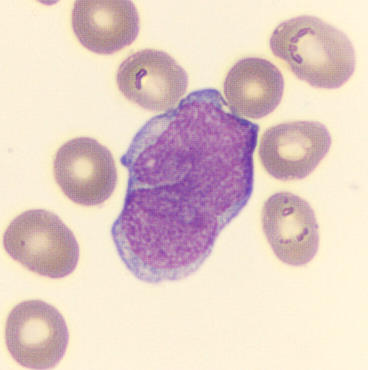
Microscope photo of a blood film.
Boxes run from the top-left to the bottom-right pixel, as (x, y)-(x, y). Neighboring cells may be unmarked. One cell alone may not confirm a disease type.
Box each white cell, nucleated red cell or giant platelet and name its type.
Acute promyelocytic leukemia (AML-M3) cell: (110, 87)-(258, 288)